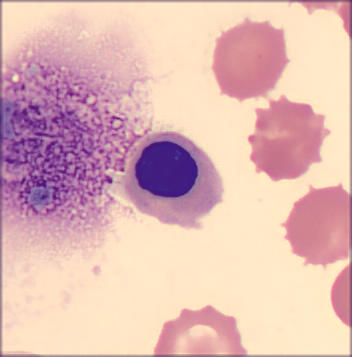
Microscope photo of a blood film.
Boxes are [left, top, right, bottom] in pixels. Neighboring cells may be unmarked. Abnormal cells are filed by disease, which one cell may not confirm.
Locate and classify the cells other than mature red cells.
Lysed cell: [0, 23, 120, 252]
Erythroblast: [124, 129, 223, 229]